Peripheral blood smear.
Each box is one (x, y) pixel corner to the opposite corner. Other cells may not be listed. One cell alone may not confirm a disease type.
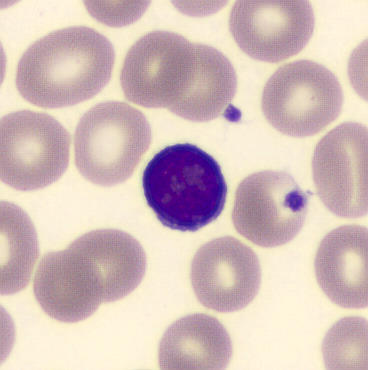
(139, 139) to (229, 233): lymphocyte